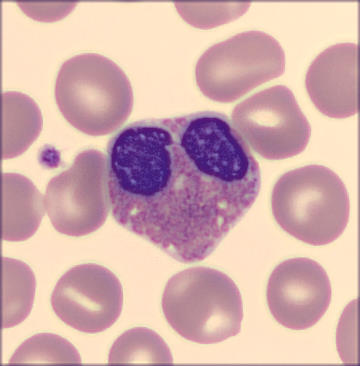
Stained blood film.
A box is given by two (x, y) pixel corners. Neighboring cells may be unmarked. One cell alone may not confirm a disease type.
(104, 111)-(261, 263): eosinophil